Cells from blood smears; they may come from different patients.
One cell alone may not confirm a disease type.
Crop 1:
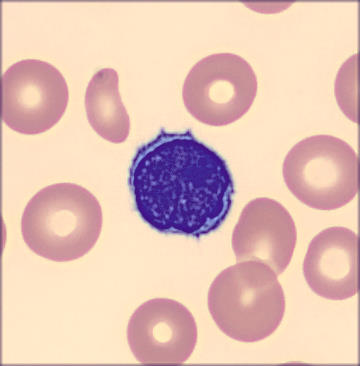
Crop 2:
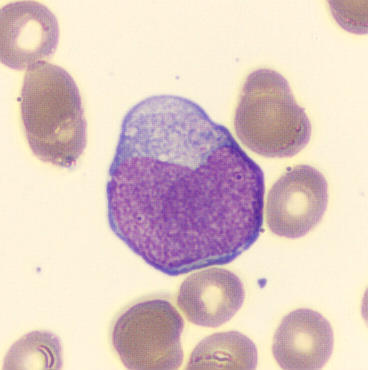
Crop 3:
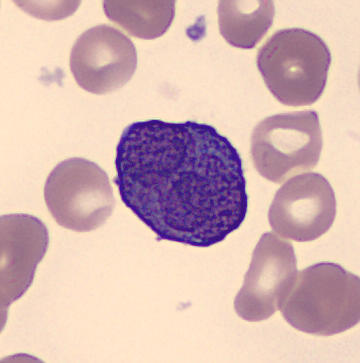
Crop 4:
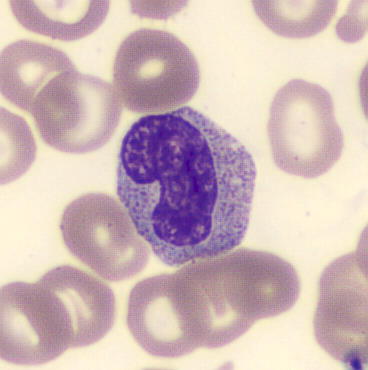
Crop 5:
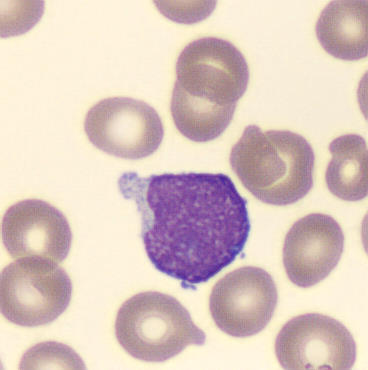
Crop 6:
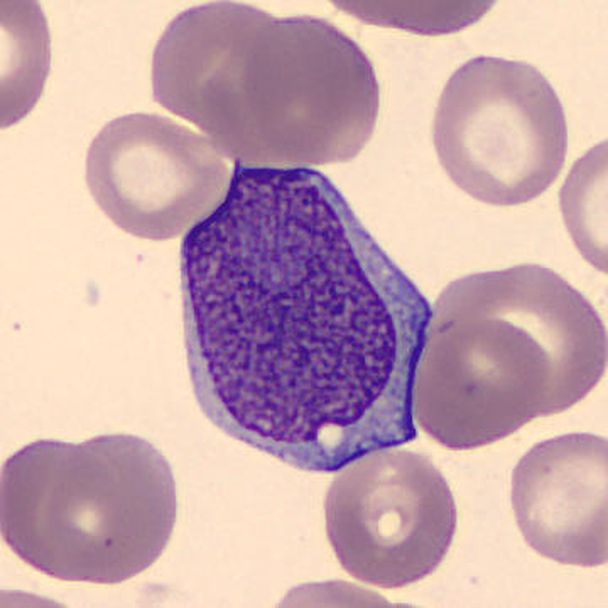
Crop 1: lymphocyte
Crop 2: acute promyelocytic leukemia (AML-M3) cell
Crop 3: acute promyelocytic leukemia (AML-M3) cell
Crop 4: metamyelocyte
Crop 5: lymphoblast
Crop 6: myeloblast